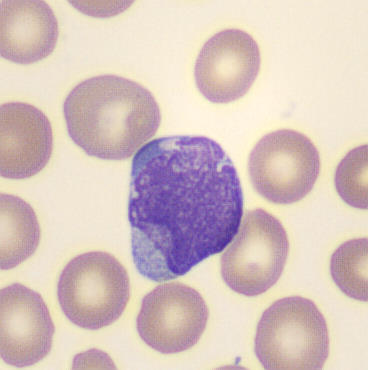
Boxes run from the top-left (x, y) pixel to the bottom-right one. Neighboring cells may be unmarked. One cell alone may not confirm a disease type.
Stained blood film.
Myeloblast: (124, 132) to (247, 283)